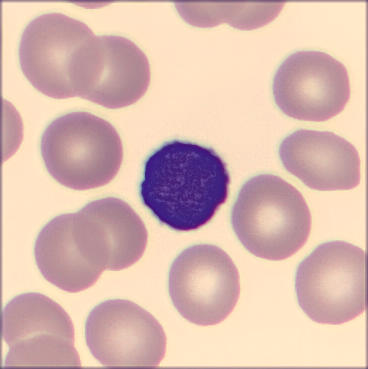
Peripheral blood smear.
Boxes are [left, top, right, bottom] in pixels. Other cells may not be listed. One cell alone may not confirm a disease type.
Lymphocyte: [137, 135, 229, 231]